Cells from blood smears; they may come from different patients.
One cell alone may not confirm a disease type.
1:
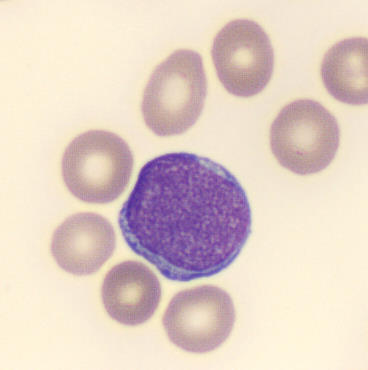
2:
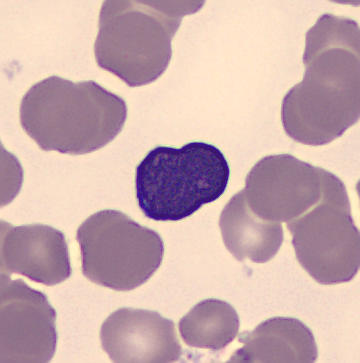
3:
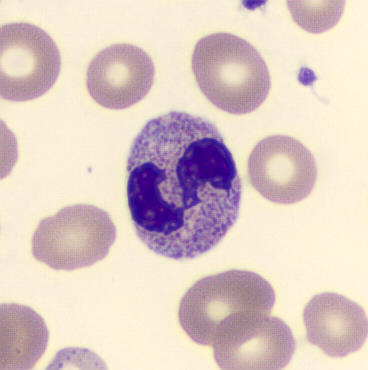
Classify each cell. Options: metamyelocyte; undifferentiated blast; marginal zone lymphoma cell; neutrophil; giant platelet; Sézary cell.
1: undifferentiated blast
2: Sézary cell
3: neutrophil